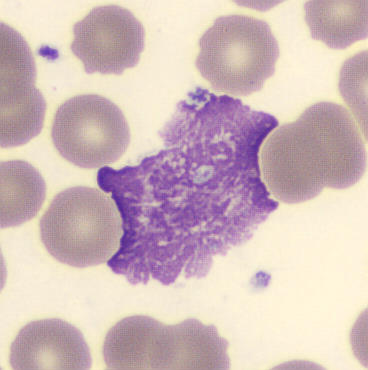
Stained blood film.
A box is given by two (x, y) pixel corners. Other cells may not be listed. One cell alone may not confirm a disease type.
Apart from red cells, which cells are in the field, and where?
Lysed cell: (98, 81)-(281, 289)